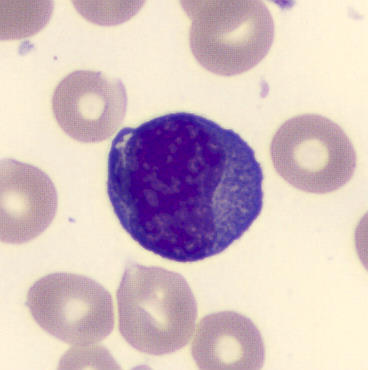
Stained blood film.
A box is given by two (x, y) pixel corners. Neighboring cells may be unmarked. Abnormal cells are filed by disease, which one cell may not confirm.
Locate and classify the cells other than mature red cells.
Hyperbasophilic/activated lymphocyte: (103, 109)-(267, 265)